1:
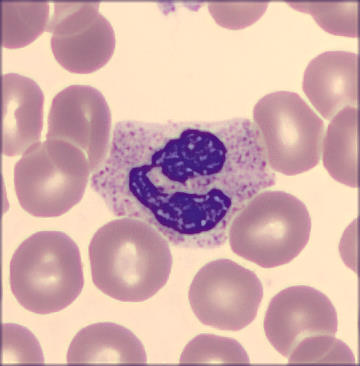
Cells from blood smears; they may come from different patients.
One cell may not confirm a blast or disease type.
Neutrophil.
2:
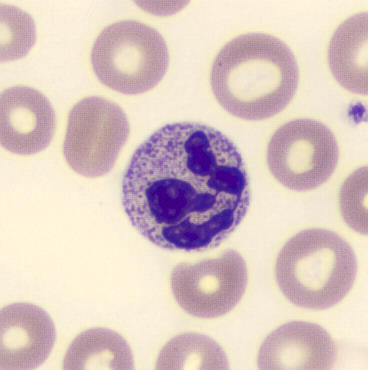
Neutrophil.